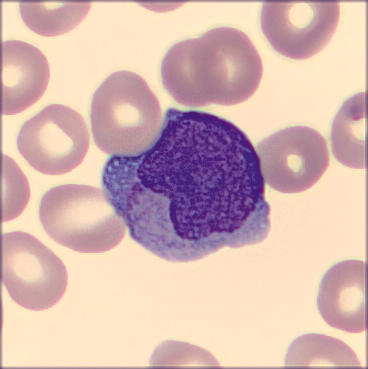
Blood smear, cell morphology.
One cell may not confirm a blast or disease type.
The cell is a myeloblast.